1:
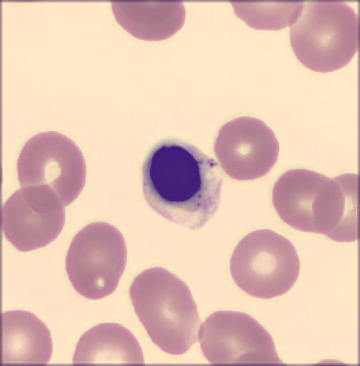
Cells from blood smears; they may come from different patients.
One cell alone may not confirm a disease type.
Erythroblast.
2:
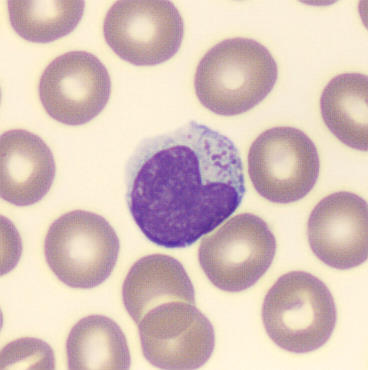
Large granular lymphocyte.